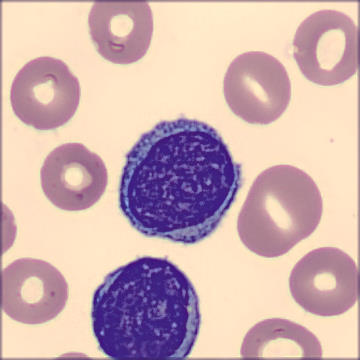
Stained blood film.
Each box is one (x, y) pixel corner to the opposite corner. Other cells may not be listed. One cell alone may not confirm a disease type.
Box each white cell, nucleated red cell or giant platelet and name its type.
Mantle cell lymphoma cell: (89, 255) to (203, 360)
Mantle cell lymphoma cell: (116, 116) to (242, 245)